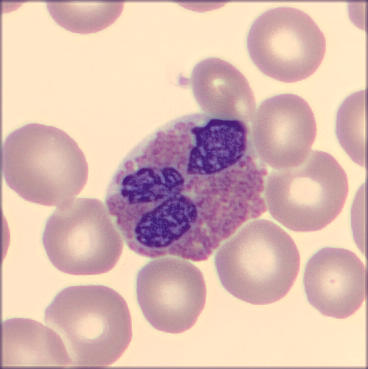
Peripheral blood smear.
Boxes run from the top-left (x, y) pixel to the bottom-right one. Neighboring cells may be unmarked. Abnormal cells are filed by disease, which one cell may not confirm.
(105, 112) to (266, 263): eosinophil